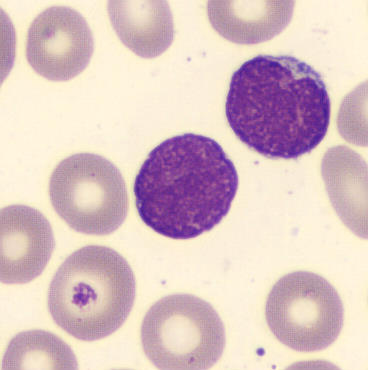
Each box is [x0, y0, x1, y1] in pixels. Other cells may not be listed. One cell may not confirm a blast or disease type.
Microscope photo of a blood film.
Mantle cell lymphoma cell: [131, 130, 240, 241]
Mantle cell lymphoma cell: [224, 50, 331, 161]